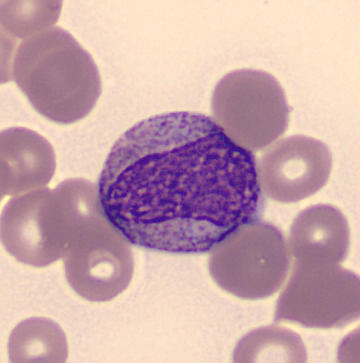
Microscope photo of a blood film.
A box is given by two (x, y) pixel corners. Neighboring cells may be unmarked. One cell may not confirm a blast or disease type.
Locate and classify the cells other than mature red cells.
Myelocyte: (94, 109)-(263, 257)